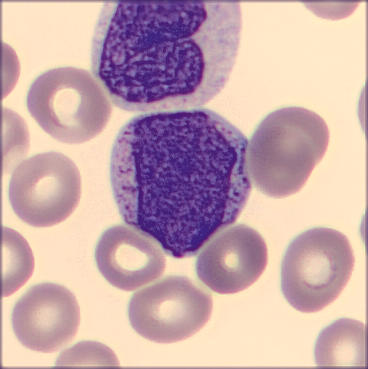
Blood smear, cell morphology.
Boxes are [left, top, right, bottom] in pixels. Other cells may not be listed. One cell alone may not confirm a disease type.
[93, 0, 248, 89]: metamyelocyte
[105, 105, 251, 256]: myelocyte